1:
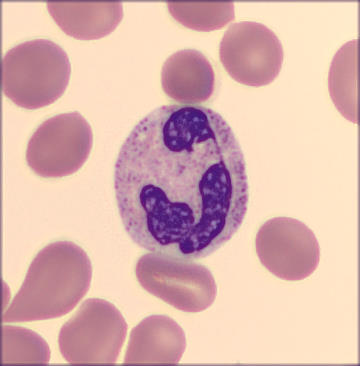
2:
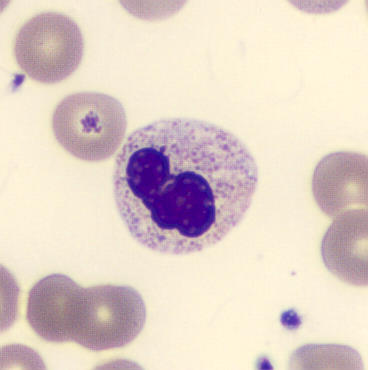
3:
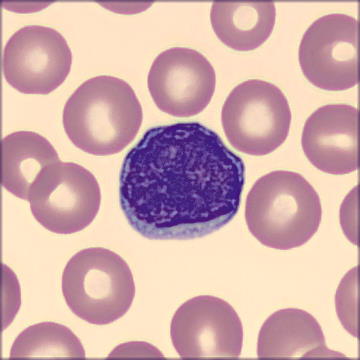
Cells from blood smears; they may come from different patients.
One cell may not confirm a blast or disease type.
1: neutrophil
2: neutrophil
3: chronic lymphocytic leukemia cell